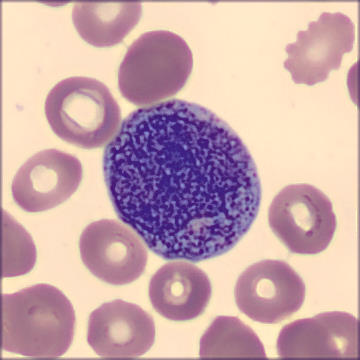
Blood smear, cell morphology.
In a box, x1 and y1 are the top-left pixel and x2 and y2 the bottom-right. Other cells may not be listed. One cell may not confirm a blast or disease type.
x1=101 y1=98 x2=264 y2=263: acute promyelocytic leukemia (AML-M3) cell